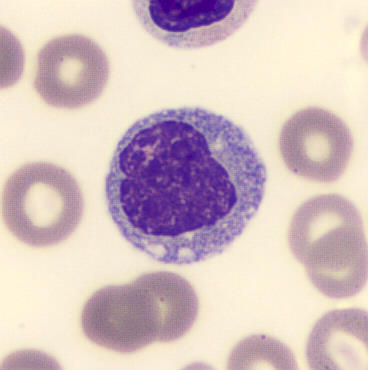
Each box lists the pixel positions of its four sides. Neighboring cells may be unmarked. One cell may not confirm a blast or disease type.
Blood smear, cell morphology.
left=101, top=104, right=269, bottom=268: monocyte